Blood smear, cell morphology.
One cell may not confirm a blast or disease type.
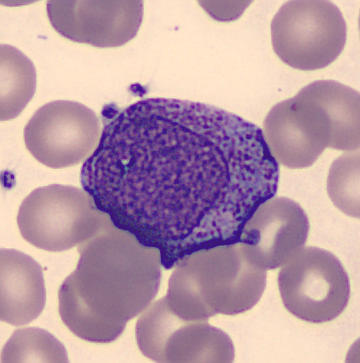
Promyelocyte.